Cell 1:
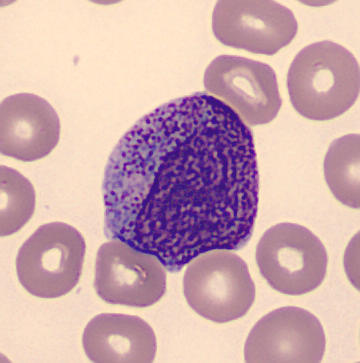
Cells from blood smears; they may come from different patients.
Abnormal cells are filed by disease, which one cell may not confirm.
Promyelocyte.
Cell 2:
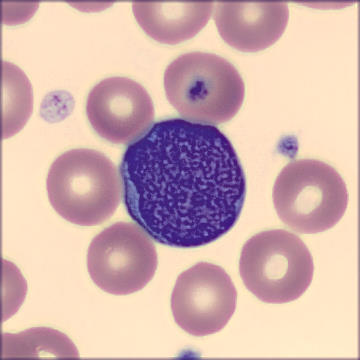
Undifferentiated blast.
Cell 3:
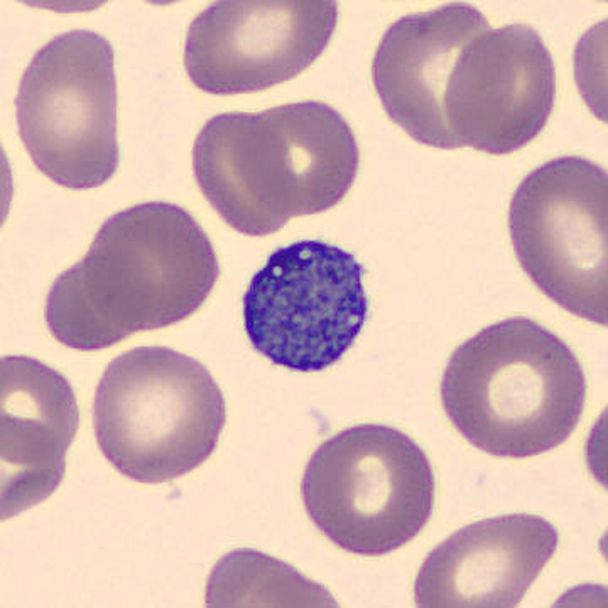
Giant platelet.
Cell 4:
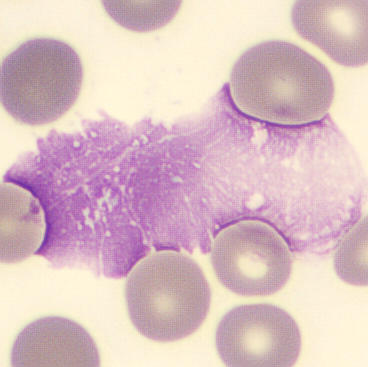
Lysed cell.